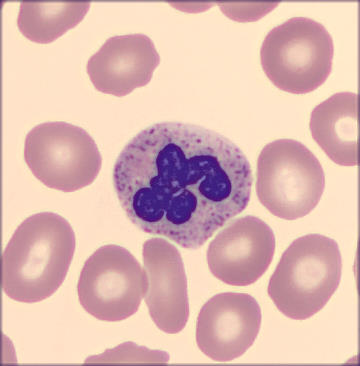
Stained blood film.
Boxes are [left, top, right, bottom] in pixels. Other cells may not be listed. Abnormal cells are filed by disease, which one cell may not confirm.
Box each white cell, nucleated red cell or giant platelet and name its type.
Neutrophil: [112, 119, 253, 250]